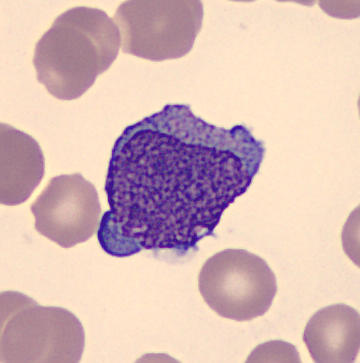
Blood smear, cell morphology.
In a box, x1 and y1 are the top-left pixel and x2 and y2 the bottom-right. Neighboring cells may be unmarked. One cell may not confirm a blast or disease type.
x1=95 y1=102 x2=266 y2=266: myeloblast